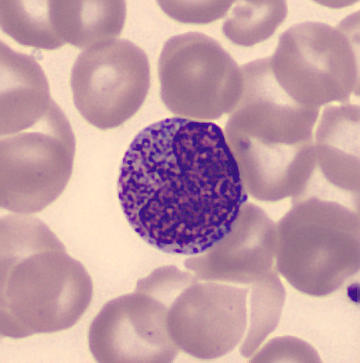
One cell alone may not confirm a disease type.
Blood smear, cell morphology.
This is a myelocyte.